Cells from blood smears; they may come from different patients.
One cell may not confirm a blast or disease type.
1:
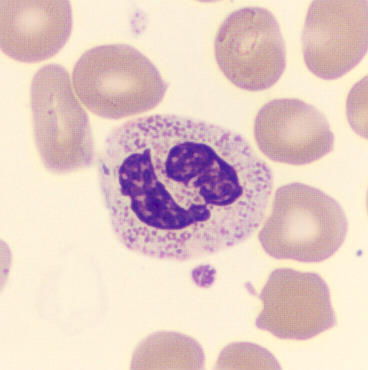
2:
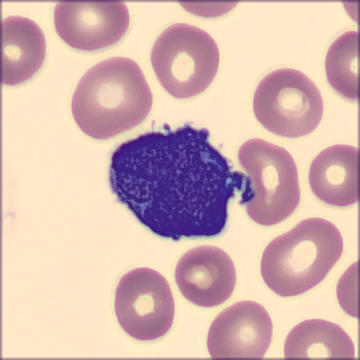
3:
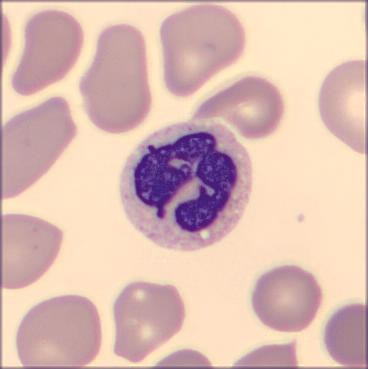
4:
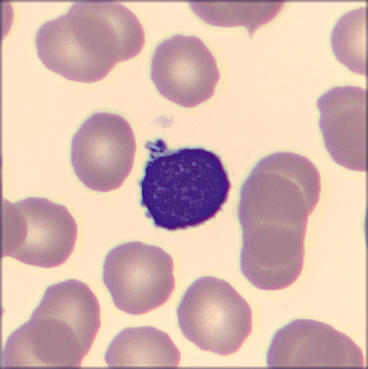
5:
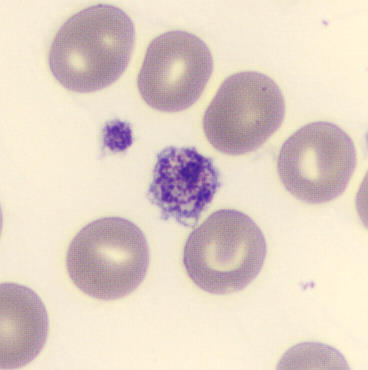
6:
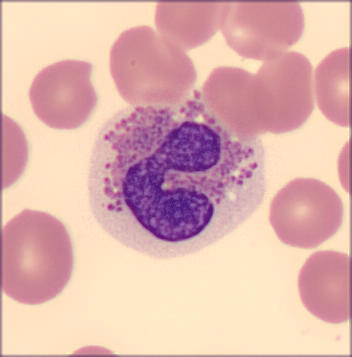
1: neutrophil
2: acute promyelocytic leukemia (AML-M3) cell
3: neutrophil
4: lymphocyte
5: giant platelet
6: eosinophil